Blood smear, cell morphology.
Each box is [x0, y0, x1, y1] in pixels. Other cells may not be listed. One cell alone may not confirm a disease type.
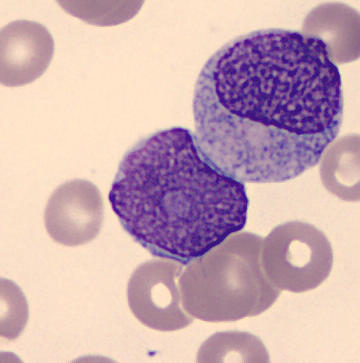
Myeloblast: [105, 125, 246, 264]
Myelocyte: [197, 2, 349, 177]